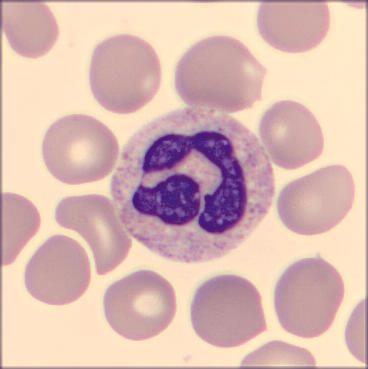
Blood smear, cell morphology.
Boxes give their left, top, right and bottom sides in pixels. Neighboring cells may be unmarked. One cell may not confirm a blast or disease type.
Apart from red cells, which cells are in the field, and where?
Neutrophil: left=109, top=105, right=275, bottom=265